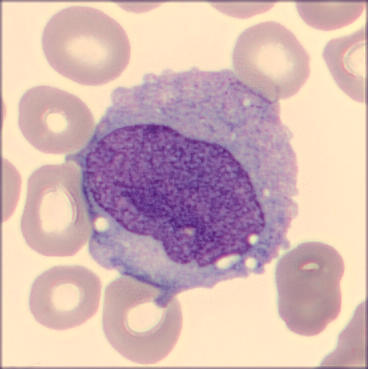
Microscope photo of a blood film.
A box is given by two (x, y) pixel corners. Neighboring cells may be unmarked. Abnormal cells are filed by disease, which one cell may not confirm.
(78, 63)-(295, 295): monoblast